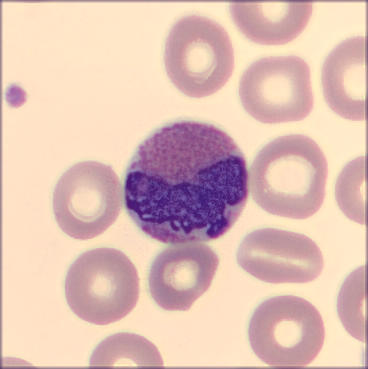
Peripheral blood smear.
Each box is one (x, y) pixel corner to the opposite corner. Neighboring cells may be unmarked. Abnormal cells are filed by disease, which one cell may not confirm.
Eosinophil: (121, 117) to (249, 246)